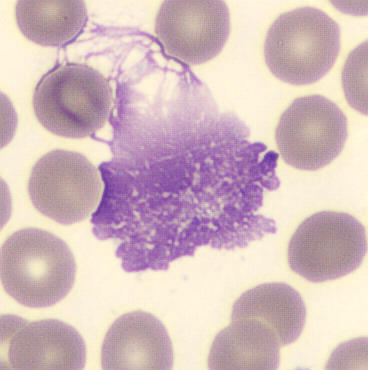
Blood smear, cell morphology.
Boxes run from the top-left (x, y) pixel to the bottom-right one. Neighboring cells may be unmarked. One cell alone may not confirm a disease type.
Lysed cell: (93, 69) to (277, 275)